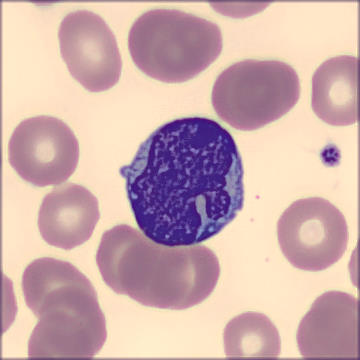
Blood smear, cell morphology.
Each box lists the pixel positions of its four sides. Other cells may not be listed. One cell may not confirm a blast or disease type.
Undifferentiated blast: left=121, top=114, right=247, bottom=248